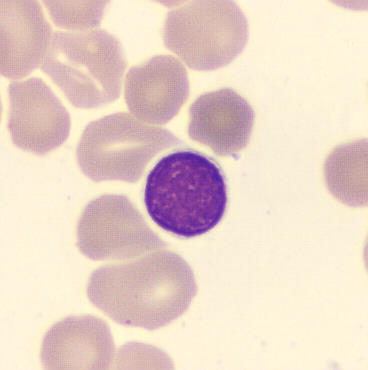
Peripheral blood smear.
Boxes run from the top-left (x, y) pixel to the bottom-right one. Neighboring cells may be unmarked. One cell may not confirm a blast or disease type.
(141, 147) to (232, 238): follicular lymphoma cell